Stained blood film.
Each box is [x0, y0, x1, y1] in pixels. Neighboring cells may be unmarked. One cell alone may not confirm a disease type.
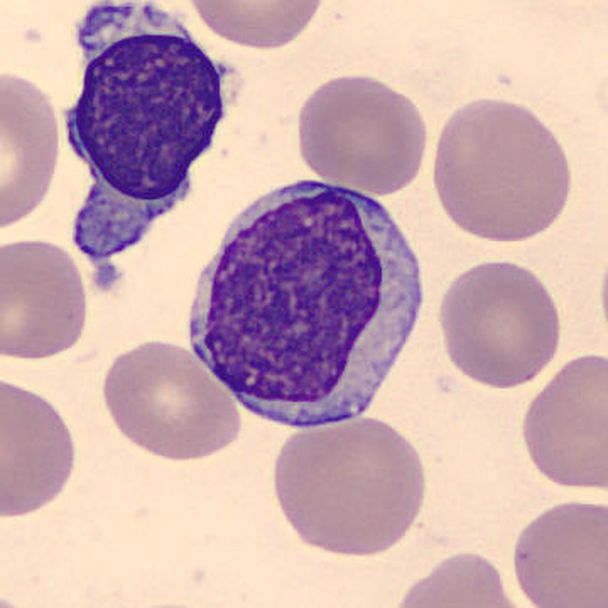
[64, 1, 229, 260]: marginal zone lymphoma cell
[189, 178, 426, 428]: marginal zone lymphoma cell